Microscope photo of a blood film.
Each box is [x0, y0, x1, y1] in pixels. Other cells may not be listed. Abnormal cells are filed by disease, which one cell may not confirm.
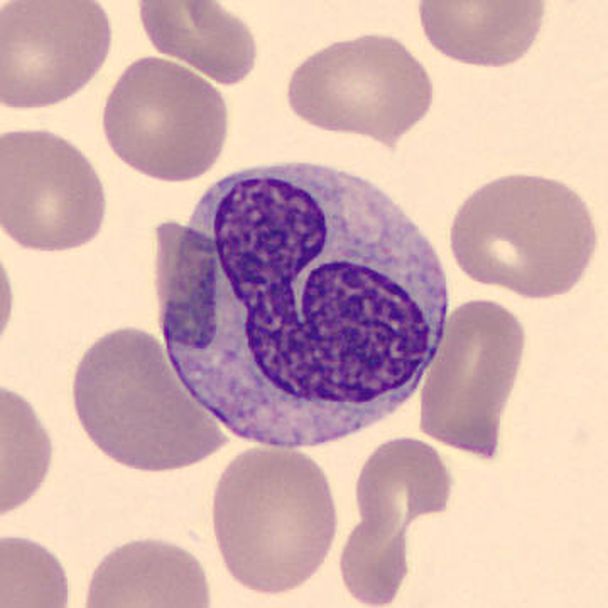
[155, 160, 450, 452]: monocyte